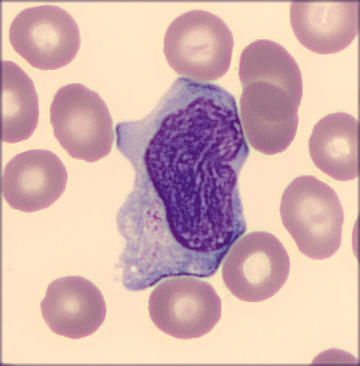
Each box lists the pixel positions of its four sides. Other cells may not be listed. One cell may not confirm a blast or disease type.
Stained blood film.
Hyperbasophilic/activated lymphocyte: left=112, top=77, right=251, bottom=292